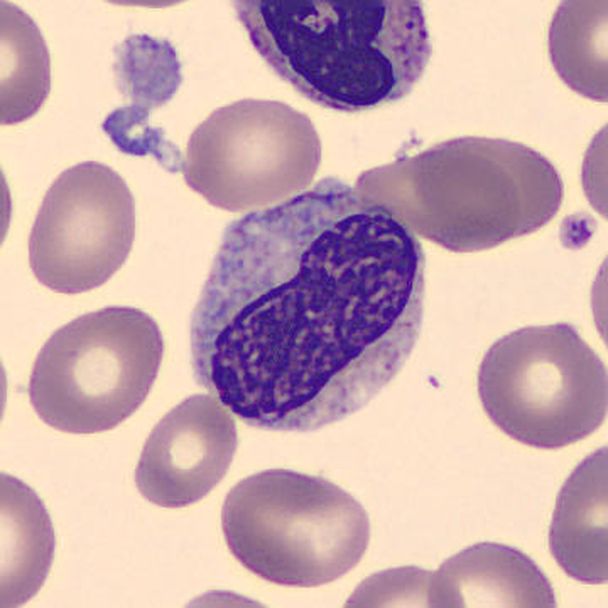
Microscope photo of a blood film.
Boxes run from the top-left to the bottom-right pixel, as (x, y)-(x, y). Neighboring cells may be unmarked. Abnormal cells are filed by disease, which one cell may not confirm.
(178, 201)-(430, 417): myelocyte